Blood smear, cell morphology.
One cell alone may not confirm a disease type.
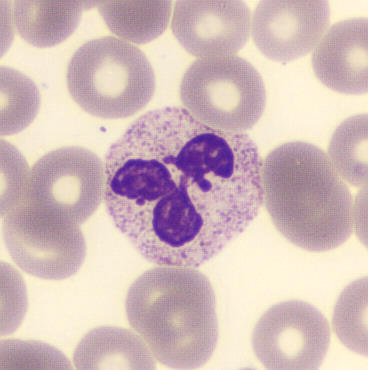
Neutrophil.